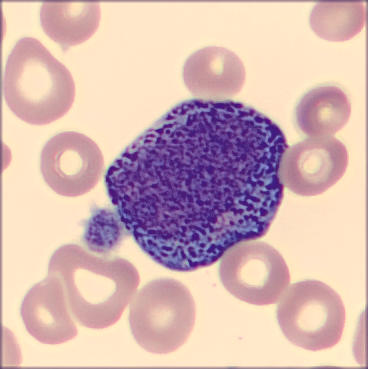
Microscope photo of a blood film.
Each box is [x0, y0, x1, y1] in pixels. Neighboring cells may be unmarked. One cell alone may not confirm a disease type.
Promyelocyte: [105, 95, 289, 273]